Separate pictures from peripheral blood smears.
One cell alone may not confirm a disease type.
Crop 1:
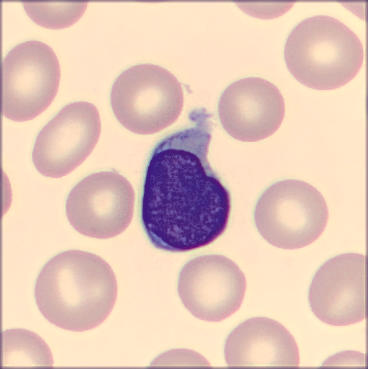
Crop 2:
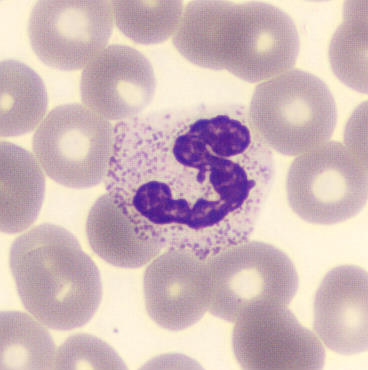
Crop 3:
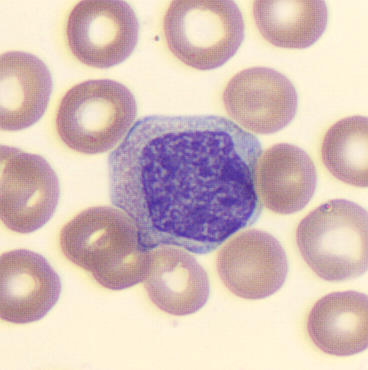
Crop 1: lymphocyte
Crop 2: neutrophil
Crop 3: myelocyte